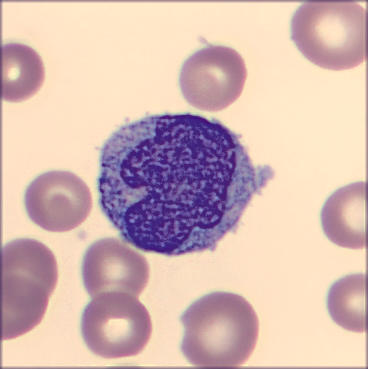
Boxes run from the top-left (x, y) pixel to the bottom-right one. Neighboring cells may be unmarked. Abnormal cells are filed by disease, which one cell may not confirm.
Peripheral blood smear.
(94, 108) to (258, 259): monocyte